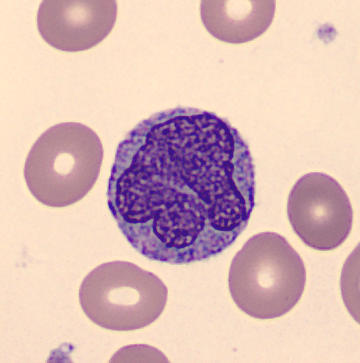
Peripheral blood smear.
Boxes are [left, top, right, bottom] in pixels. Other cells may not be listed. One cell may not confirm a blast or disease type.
[104, 104, 257, 265]: monoblast